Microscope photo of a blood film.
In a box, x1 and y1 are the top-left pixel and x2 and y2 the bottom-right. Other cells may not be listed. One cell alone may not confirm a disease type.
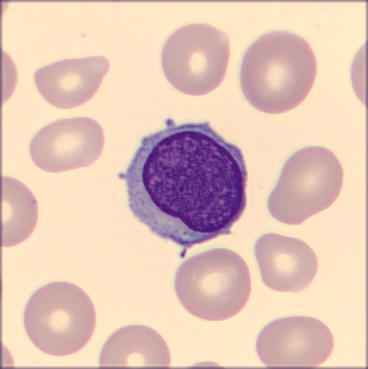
Lymphoblast: x1=122 y1=119 x2=248 y2=246